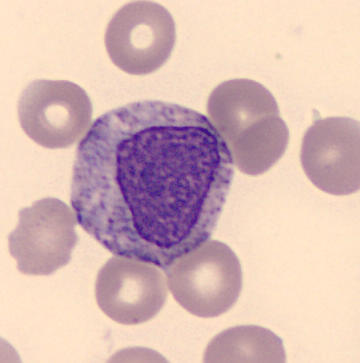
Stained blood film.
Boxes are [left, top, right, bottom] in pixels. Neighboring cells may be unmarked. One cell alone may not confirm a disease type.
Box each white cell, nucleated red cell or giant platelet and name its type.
Myelocyte: [66, 97, 235, 270]